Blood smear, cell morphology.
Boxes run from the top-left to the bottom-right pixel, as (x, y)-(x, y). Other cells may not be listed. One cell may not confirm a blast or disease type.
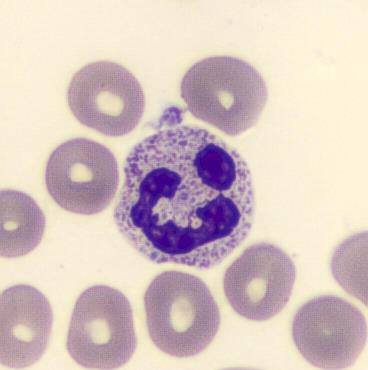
Neutrophil: (112, 107)-(258, 271)